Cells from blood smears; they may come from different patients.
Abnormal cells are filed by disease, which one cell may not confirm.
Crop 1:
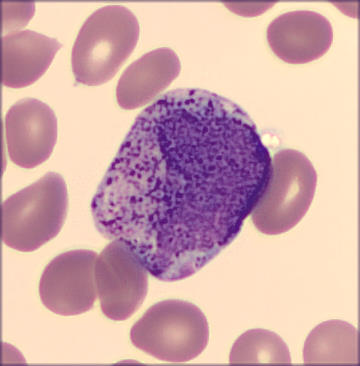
Promyelocyte.
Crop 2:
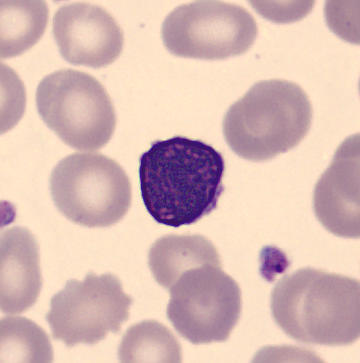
Sézary cell.
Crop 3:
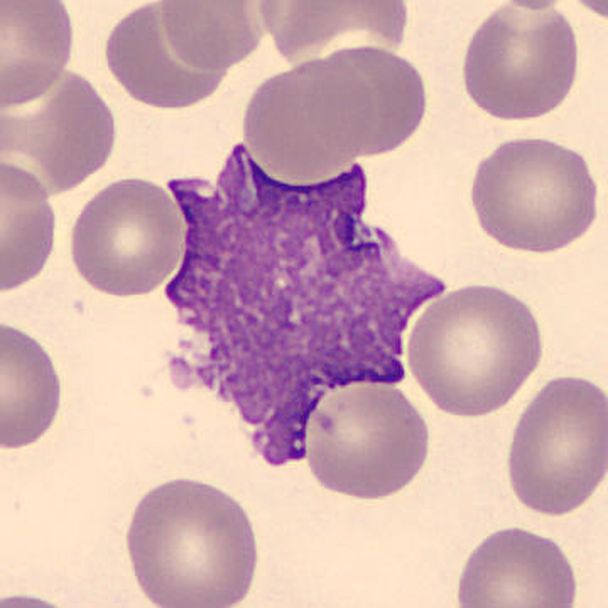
Lysed cell.
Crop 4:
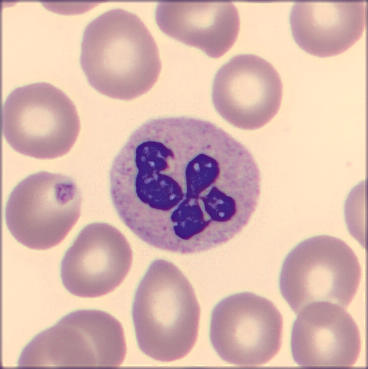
Neutrophil.
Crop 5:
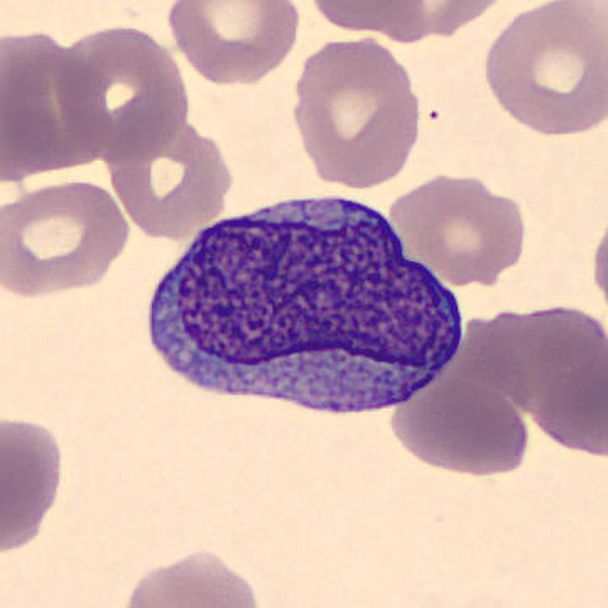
Myeloblast.
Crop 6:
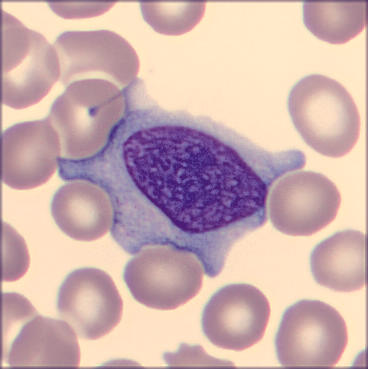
Hyperbasophilic/activated lymphocyte.